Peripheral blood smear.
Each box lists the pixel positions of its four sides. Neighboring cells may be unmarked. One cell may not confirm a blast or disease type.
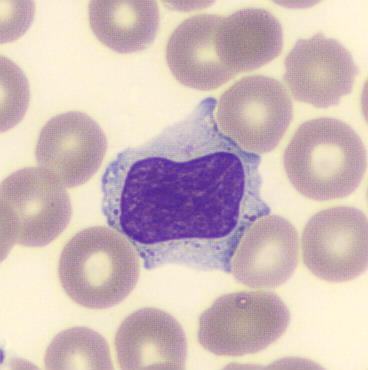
left=98, top=102, right=266, bottom=274: hyperbasophilic/activated lymphocyte